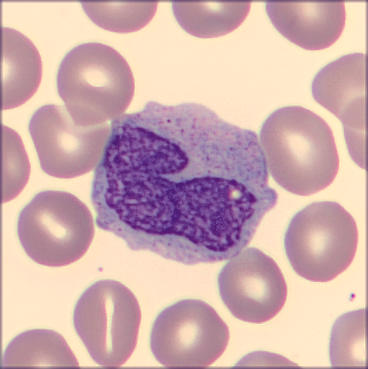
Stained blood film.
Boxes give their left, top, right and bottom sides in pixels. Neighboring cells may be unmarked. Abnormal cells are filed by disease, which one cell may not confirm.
Monocyte: left=89, top=99, right=273, bottom=266